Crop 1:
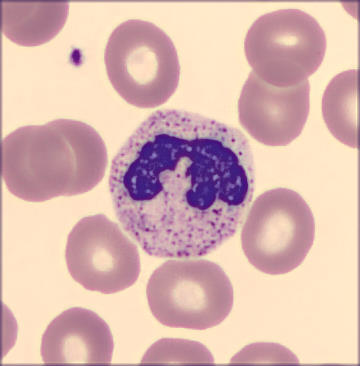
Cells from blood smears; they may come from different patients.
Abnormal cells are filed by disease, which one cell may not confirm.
Neutrophil.
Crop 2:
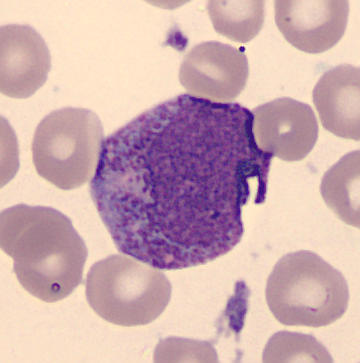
Promyelocyte.
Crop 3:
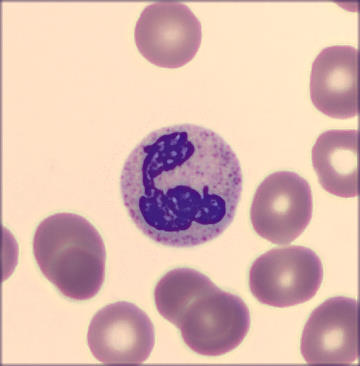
Neutrophil.